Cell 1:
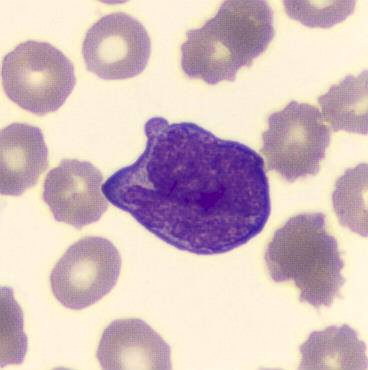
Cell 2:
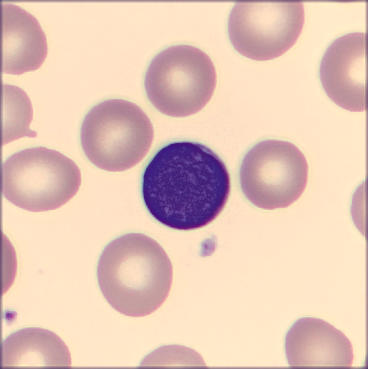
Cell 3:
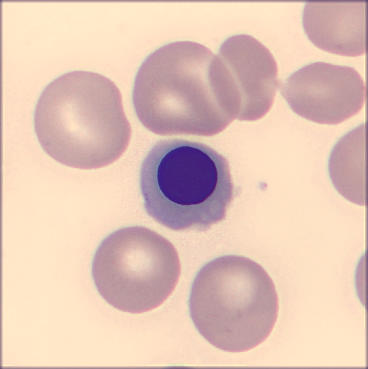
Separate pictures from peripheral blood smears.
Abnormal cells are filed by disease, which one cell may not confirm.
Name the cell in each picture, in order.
Cell 1: acute promyelocytic leukemia (AML-M3) cell
Cell 2: follicular lymphoma cell
Cell 3: erythroblast